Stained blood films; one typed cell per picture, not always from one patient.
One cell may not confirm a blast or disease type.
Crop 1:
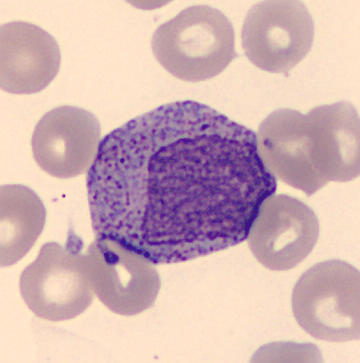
Promyelocyte.
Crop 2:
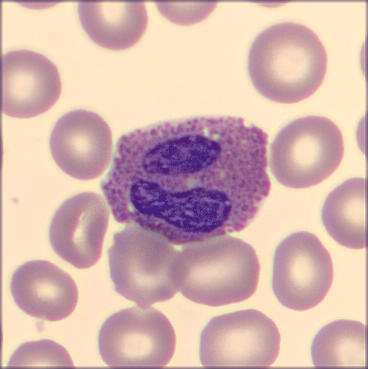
Eosinophil.
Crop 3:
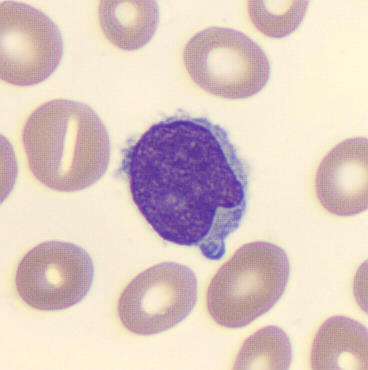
Lymphocyte.
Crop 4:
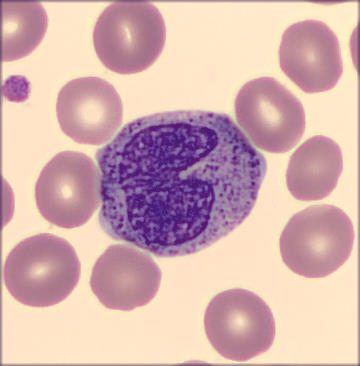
Metamyelocyte.
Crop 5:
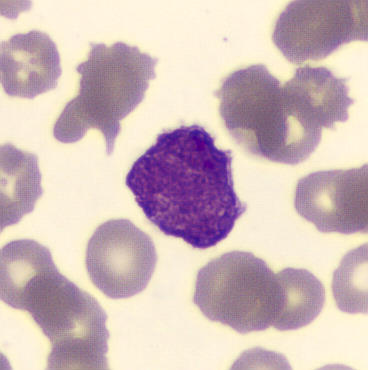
Acute promyelocytic leukemia (AML-M3) cell.
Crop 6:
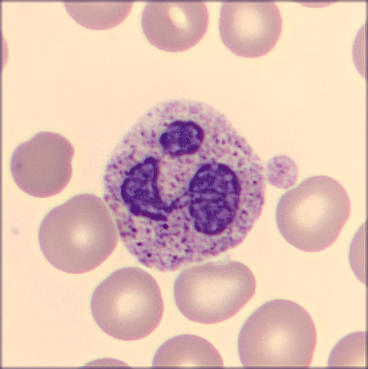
Neutrophil.